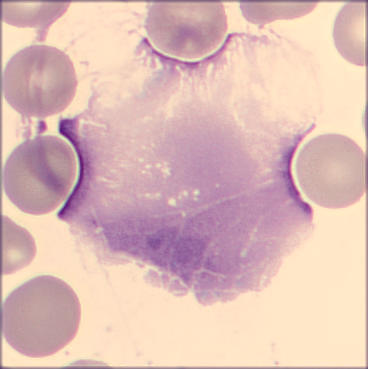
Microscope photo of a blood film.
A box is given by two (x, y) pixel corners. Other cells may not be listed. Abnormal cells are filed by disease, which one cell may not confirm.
Lysed cell: (60, 85)-(309, 300)